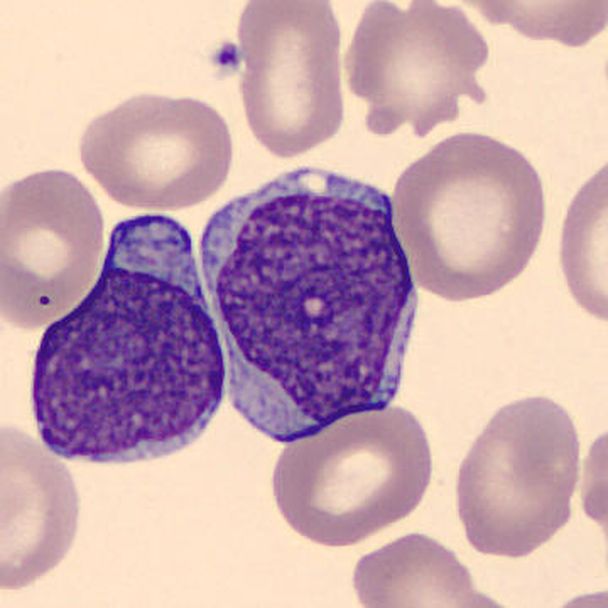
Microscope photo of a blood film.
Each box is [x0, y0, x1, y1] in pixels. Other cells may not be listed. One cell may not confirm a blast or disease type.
Myeloblast: [31, 211, 226, 469]
Myeloblast: [199, 164, 423, 441]